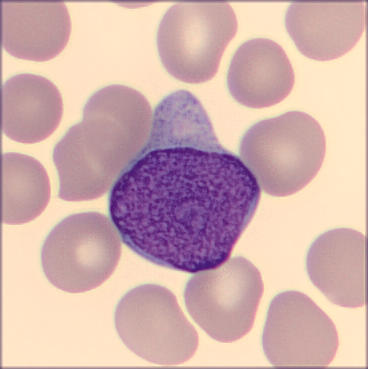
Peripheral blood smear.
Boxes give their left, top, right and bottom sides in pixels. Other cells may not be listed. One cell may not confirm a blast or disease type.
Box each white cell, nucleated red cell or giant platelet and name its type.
Myeloblast: left=107, top=89, right=260, bottom=275